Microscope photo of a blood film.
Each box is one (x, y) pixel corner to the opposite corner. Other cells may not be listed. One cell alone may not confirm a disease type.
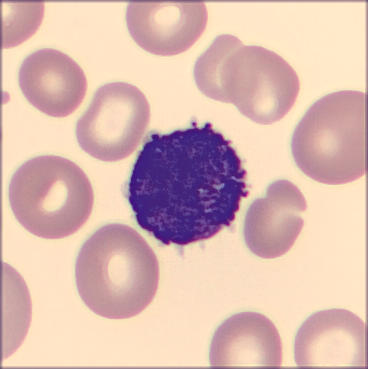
Basophil: (125, 121) to (248, 248)